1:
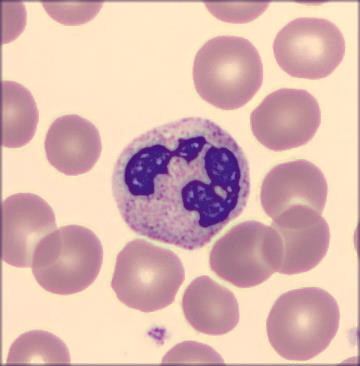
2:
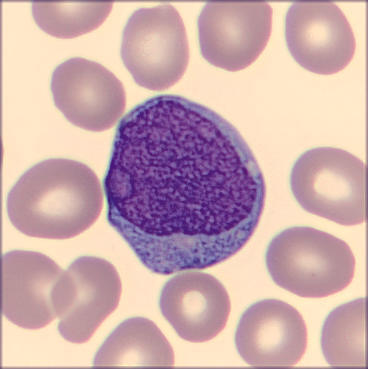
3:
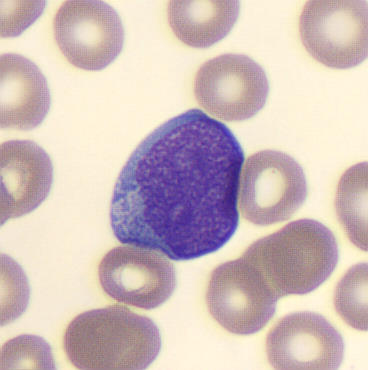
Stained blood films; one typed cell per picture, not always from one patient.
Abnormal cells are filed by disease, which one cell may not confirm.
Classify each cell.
1: neutrophil
2: myeloblast
3: myeloblast